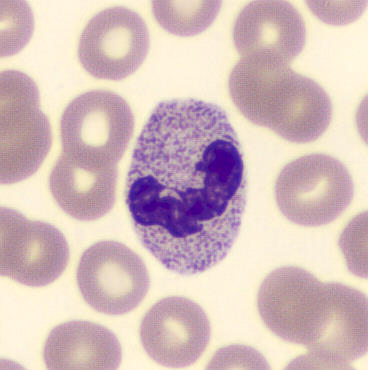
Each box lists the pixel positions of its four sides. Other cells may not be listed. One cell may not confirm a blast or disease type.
Microscope photo of a blood film.
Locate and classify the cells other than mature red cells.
Neutrophil: left=123, top=97, right=252, bottom=277